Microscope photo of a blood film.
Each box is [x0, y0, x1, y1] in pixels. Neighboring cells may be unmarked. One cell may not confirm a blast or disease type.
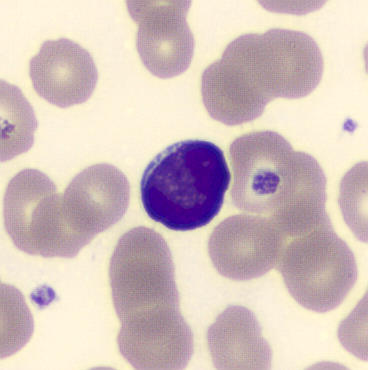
Chronic lymphocytic leukemia cell: [137, 135, 231, 231]